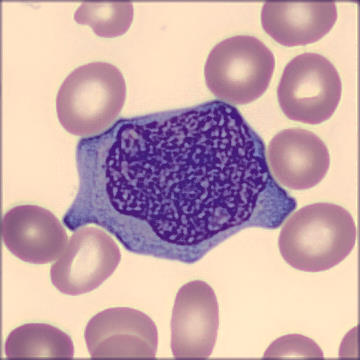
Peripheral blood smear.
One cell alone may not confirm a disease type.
Cell type: lymphoblast.